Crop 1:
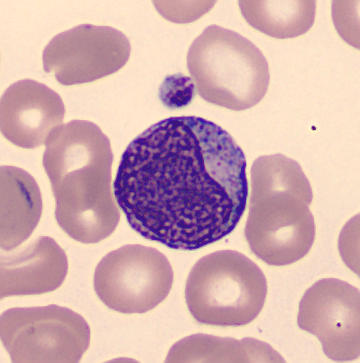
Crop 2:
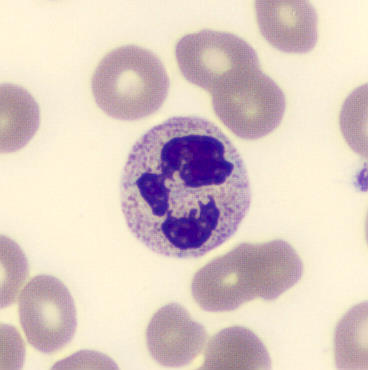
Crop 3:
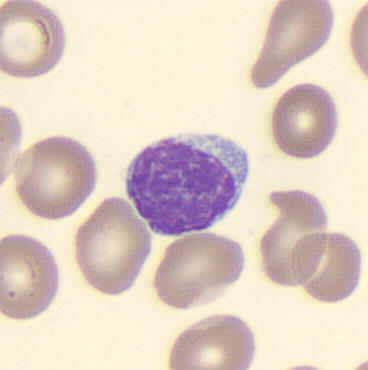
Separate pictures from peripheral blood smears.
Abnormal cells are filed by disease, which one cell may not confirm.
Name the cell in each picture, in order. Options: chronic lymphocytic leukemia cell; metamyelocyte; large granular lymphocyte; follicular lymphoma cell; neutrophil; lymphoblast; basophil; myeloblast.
Crop 1: large granular lymphocyte
Crop 2: neutrophil
Crop 3: chronic lymphocytic leukemia cell